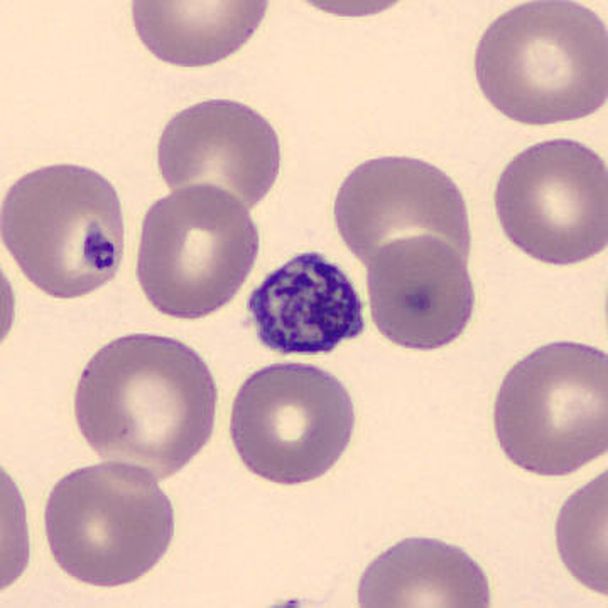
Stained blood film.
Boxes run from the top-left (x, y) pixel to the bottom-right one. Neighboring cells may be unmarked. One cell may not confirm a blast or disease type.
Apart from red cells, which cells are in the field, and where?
Giant platelet: (229, 236) to (377, 356)